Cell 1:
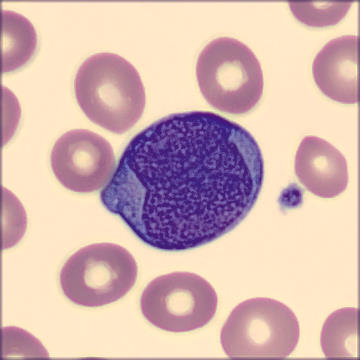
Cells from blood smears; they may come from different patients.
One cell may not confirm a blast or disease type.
Acute promyelocytic leukemia (AML-M3) cell.
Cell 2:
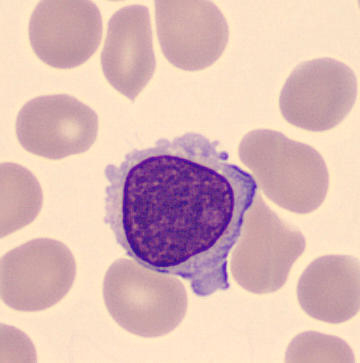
Marginal zone lymphoma cell.
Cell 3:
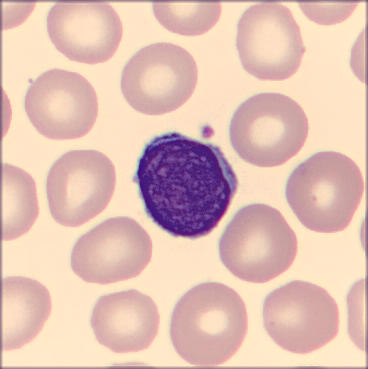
Sézary cell.